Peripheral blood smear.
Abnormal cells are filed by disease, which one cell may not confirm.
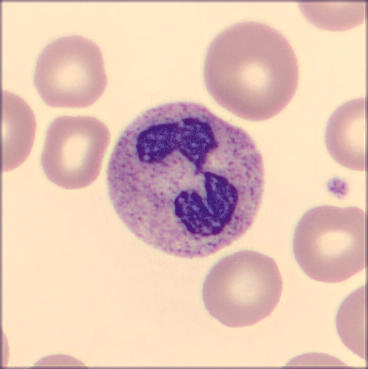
Neutrophil.